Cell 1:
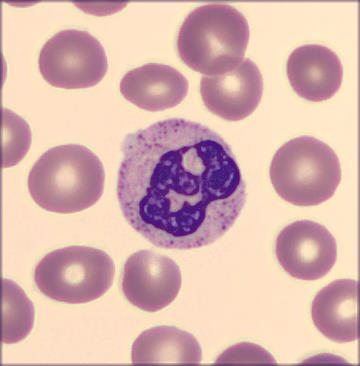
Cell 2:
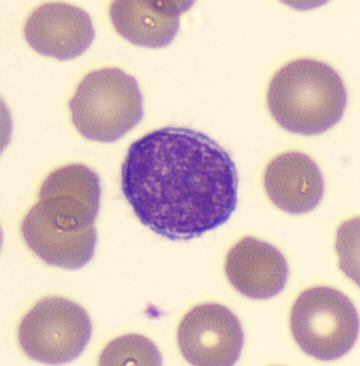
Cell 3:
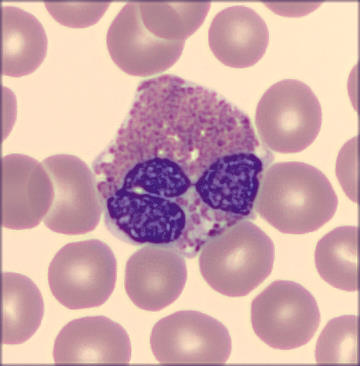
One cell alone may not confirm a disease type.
Stained blood films; one typed cell per picture, not always from one patient.
Cell 1: neutrophil
Cell 2: mantle cell lymphoma cell
Cell 3: eosinophil